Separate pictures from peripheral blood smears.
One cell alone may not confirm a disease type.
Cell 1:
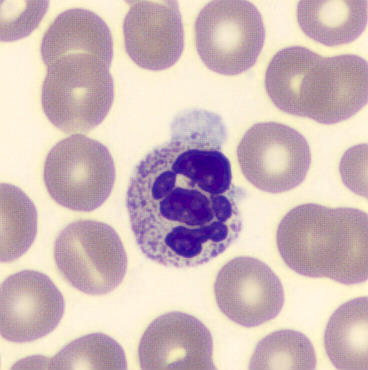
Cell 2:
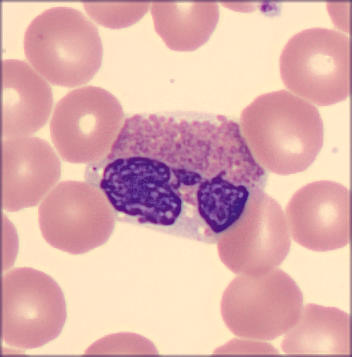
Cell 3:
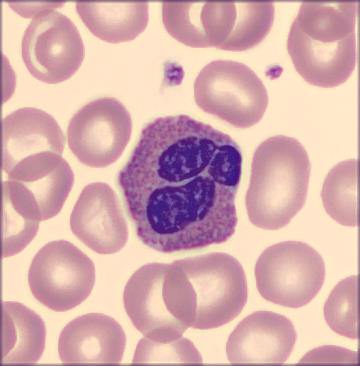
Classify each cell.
Cell 1: neutrophil
Cell 2: eosinophil
Cell 3: eosinophil